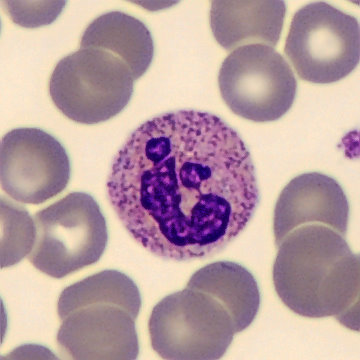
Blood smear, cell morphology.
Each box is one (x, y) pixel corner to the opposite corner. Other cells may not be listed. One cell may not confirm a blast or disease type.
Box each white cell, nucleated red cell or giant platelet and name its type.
Neutrophil: (104, 105) to (261, 263)